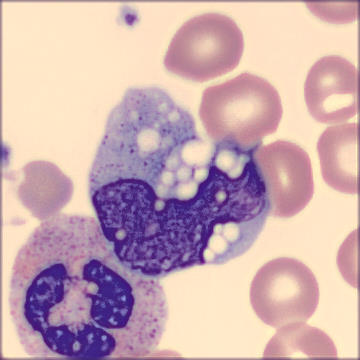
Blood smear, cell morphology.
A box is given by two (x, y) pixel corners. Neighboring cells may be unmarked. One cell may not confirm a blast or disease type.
Monocyte: (85, 85)-(268, 281)